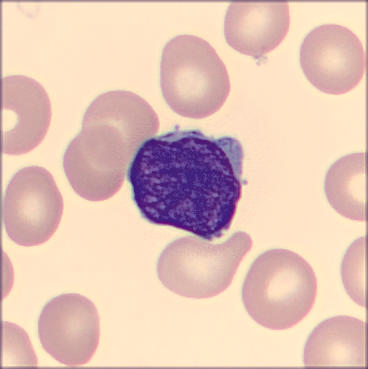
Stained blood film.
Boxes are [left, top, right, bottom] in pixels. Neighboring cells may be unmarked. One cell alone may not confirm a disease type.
Sézary cell: [128, 125, 244, 239]